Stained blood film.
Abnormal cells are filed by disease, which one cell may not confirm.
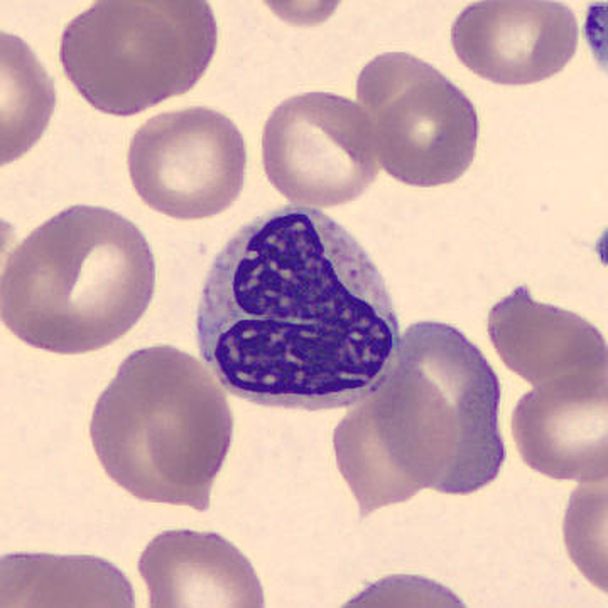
This is a metamyelocyte.